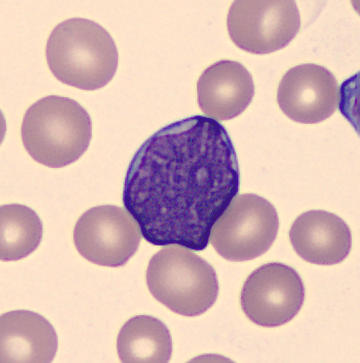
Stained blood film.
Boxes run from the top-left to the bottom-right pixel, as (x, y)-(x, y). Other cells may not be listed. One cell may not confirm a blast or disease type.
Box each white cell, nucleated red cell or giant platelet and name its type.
Lymphoblast: (120, 114)-(242, 251)